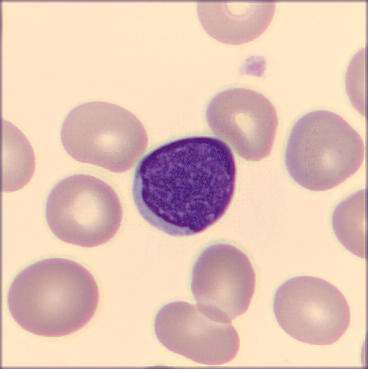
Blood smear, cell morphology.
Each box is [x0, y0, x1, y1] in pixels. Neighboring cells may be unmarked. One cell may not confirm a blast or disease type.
Follicular lymphoma cell: [131, 134, 237, 238]